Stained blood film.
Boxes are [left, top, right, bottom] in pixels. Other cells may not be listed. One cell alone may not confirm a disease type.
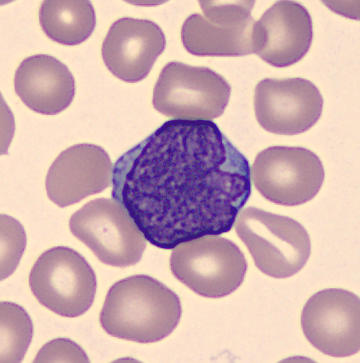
Lymphoblast: [109, 117, 251, 251]